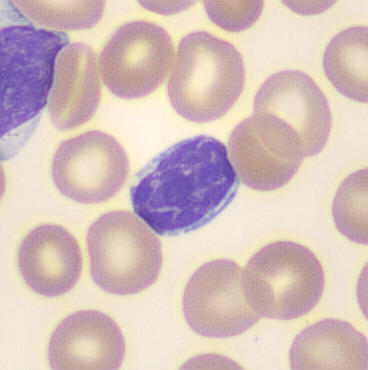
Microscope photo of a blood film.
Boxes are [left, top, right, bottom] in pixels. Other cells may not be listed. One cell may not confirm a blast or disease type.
[0, 3, 70, 168]: chronic lymphocytic leukemia cell
[128, 131, 242, 238]: chronic lymphocytic leukemia cell